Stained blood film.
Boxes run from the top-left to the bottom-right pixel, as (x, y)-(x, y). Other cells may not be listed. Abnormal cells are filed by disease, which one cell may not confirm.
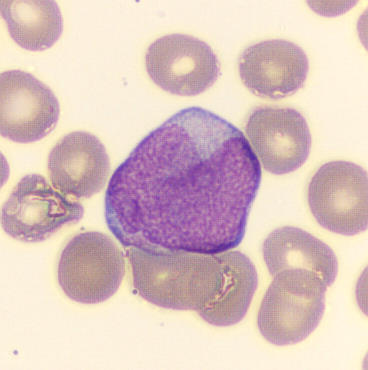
Acute promyelocytic leukemia (AML-M3) cell: (102, 103)-(262, 257)